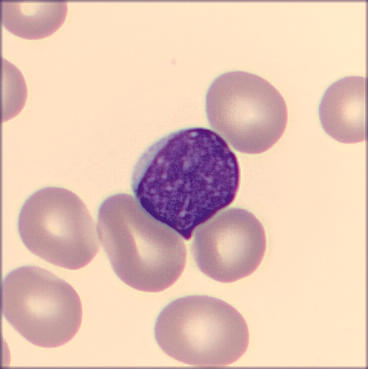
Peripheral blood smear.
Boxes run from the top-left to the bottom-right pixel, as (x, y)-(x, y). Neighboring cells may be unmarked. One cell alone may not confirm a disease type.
Lymphocyte: (130, 124)-(240, 240)